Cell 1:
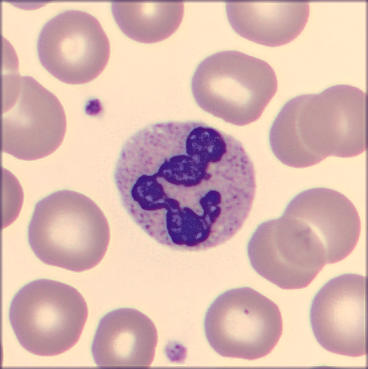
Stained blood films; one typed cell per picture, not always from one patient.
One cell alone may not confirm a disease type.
Neutrophil.
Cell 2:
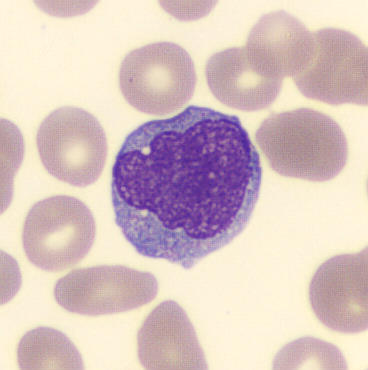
Monocyte.